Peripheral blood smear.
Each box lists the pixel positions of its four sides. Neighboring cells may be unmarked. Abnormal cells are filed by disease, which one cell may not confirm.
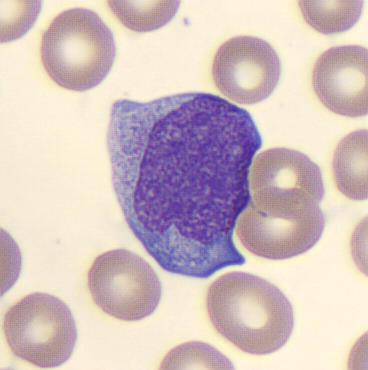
Myeloblast: left=101, top=86, right=264, bottom=281